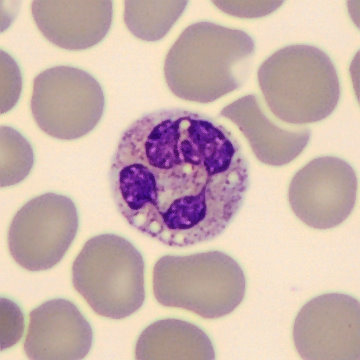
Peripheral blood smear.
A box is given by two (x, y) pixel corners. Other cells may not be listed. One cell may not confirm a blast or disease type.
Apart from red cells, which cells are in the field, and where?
Neutrophil: (106, 103)-(250, 250)